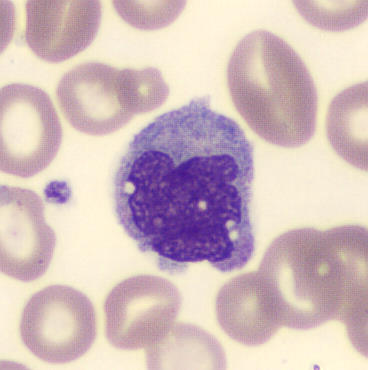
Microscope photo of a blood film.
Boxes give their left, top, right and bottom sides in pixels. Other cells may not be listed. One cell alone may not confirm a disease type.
Monocyte: left=110, top=100, right=260, bottom=276